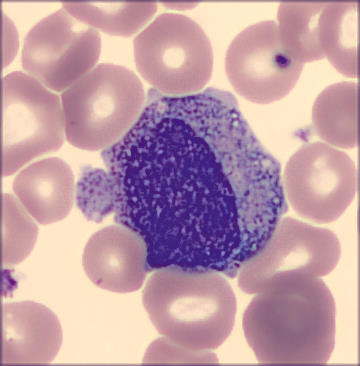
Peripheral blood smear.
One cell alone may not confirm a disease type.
The cell is a promyelocyte.